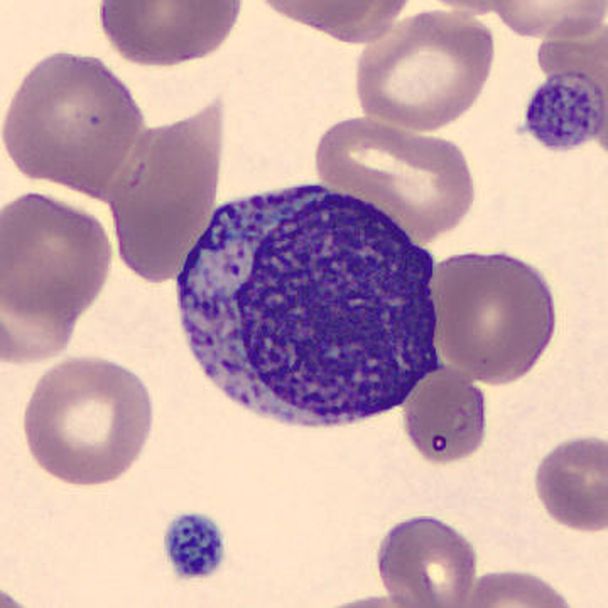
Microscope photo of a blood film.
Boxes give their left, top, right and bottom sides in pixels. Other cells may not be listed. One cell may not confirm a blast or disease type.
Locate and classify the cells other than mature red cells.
Myelocyte: left=174, top=181, right=441, bottom=430